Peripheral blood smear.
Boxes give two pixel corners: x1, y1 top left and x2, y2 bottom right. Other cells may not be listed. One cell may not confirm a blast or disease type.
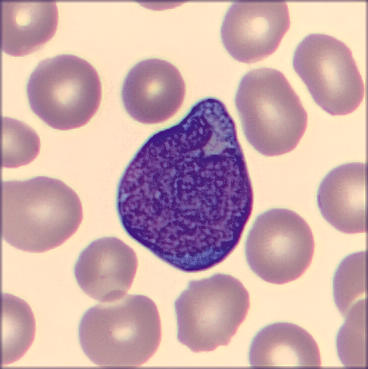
Myeloblast: x1=113 y1=99 x2=256 y2=273